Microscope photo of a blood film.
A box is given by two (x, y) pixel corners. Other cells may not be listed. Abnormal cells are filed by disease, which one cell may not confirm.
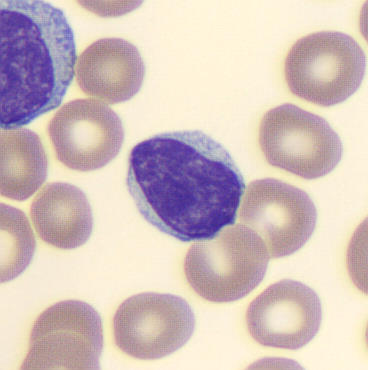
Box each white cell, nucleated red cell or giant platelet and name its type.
Chronic lymphocytic leukemia cell: (0, 0)-(76, 131)
Chronic lymphocytic leukemia cell: (124, 126)-(247, 243)